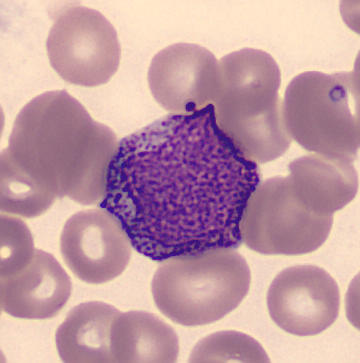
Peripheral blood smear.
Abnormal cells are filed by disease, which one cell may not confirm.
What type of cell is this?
Promyelocyte.